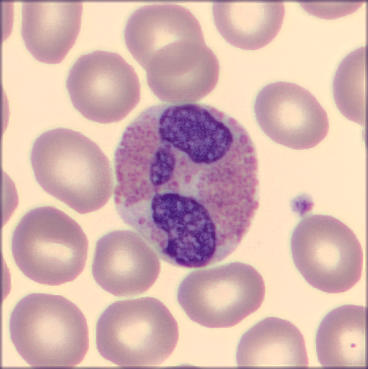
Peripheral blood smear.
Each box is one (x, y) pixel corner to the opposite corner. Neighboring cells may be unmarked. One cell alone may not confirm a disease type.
Eosinophil: (112, 102) to (260, 269)